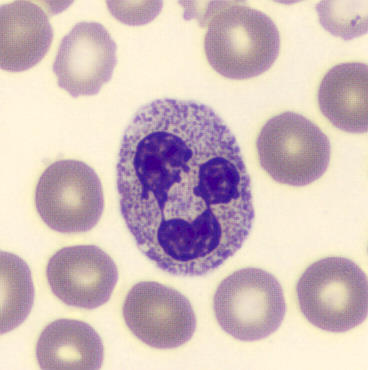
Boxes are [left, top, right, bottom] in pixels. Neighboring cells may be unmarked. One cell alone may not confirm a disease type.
Microscope photo of a blood film.
Neutrophil: [111, 96, 259, 279]